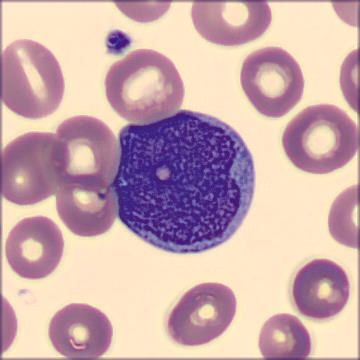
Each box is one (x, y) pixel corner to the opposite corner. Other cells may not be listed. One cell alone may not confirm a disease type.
Microscope photo of a blood film.
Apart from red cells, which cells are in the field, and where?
Acute promyelocytic leukemia (AML-M3) cell: (110, 107) to (259, 256)